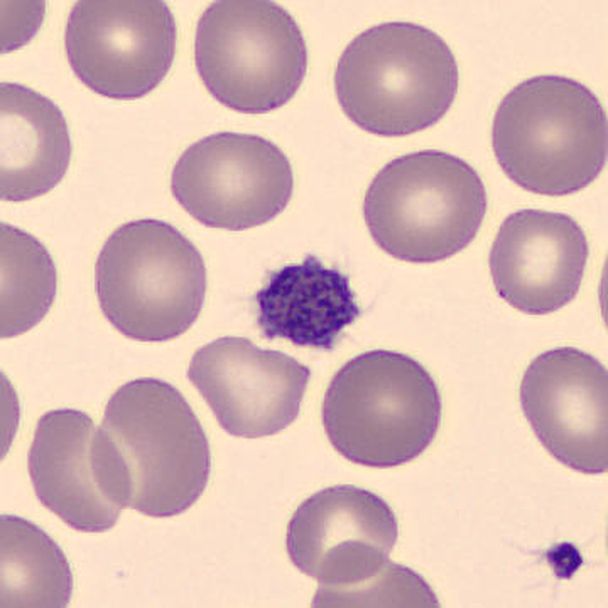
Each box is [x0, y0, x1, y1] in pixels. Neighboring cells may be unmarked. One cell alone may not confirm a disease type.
Stained blood film.
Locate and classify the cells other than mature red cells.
Giant platelet: [253, 255, 362, 347]